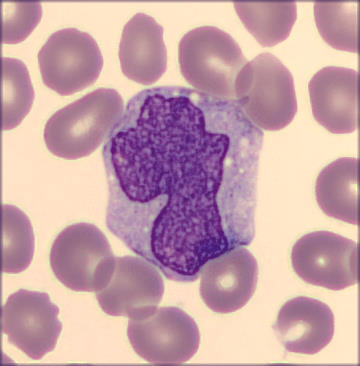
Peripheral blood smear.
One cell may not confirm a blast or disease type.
The cell is a monocyte.